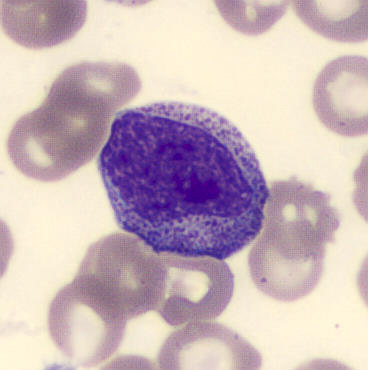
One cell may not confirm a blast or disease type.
Blood smear, cell morphology.
Cell type: promyelocyte.